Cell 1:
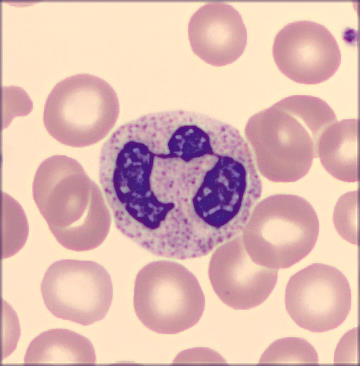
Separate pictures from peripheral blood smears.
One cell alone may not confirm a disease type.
Neutrophil.
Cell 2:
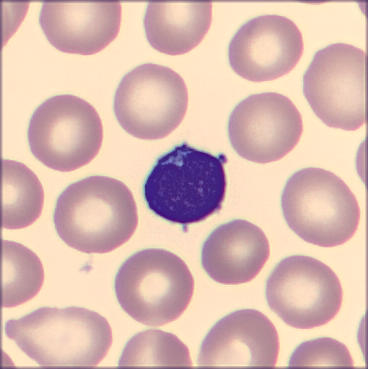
Lymphocyte.
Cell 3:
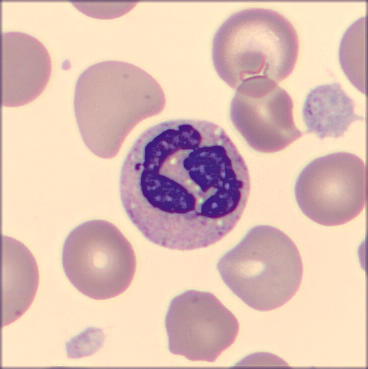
Neutrophil.
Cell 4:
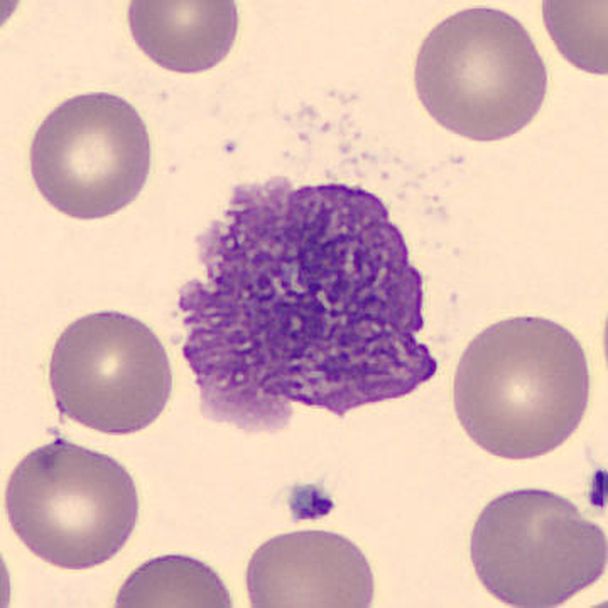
Lysed cell.
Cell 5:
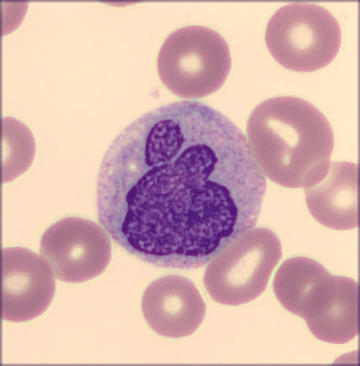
Monocyte.
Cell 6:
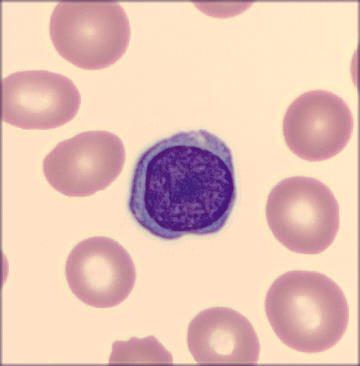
Lymphocyte.